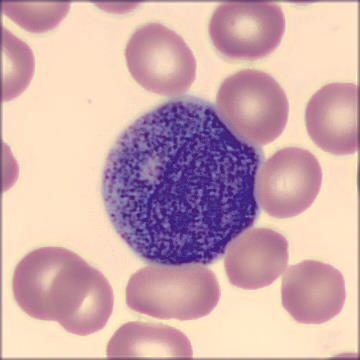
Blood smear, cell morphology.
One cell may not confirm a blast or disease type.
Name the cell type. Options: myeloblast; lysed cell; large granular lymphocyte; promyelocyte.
Promyelocyte.